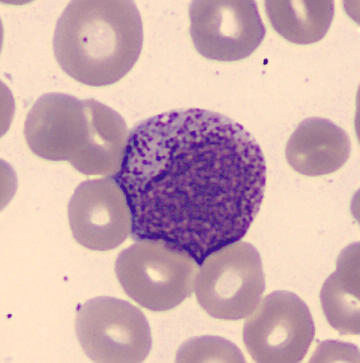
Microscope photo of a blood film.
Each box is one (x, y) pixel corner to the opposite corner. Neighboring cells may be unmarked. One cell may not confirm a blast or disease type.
Promyelocyte: (115, 105) to (268, 265)